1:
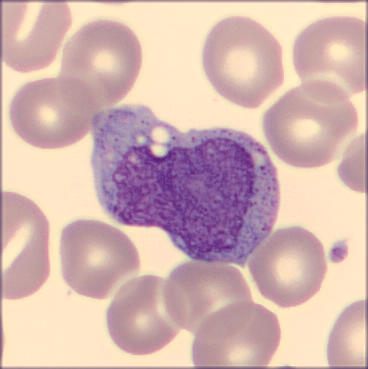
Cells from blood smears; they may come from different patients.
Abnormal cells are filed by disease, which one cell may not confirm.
Monocyte.
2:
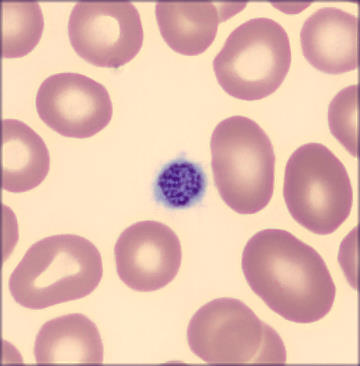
Giant platelet.
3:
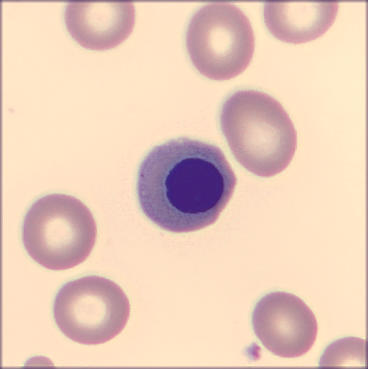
Erythroblast.